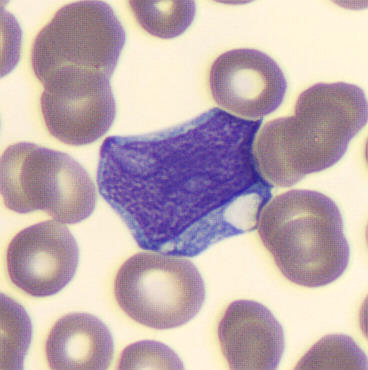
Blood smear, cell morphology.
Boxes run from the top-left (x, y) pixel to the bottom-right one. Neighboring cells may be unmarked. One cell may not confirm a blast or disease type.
Myeloblast: (94, 103) to (271, 261)